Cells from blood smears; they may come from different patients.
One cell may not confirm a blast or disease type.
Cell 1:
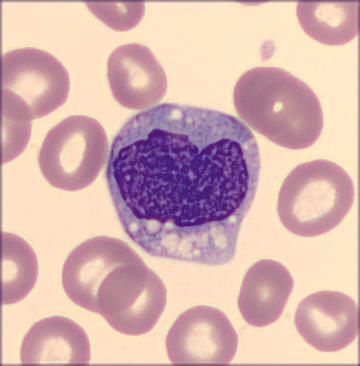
Monocyte.
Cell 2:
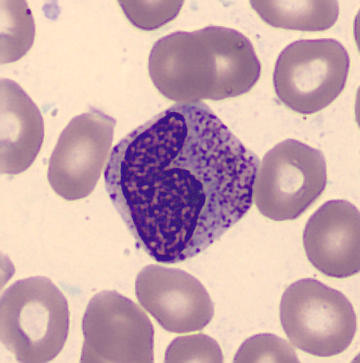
Metamyelocyte.
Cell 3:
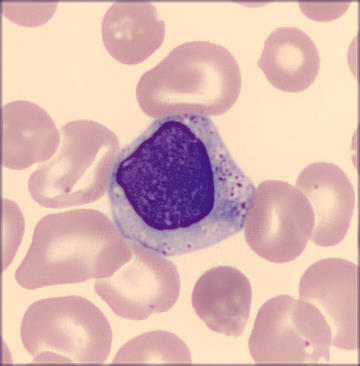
Large granular lymphocyte.
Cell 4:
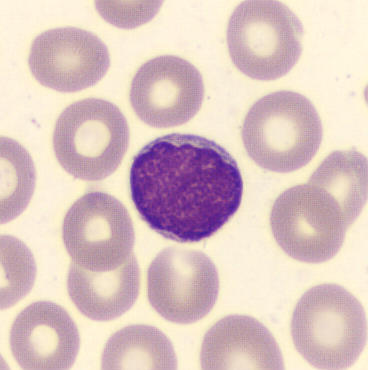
Mantle cell lymphoma cell.
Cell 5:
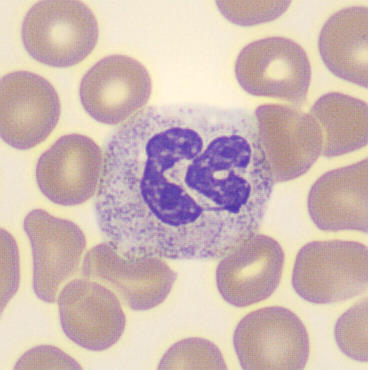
Neutrophil.
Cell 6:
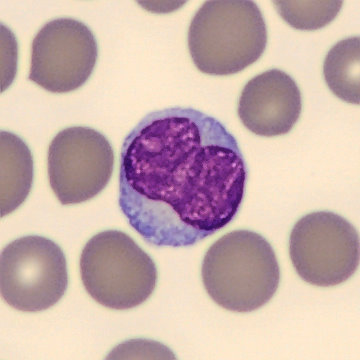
Follicular lymphoma cell.
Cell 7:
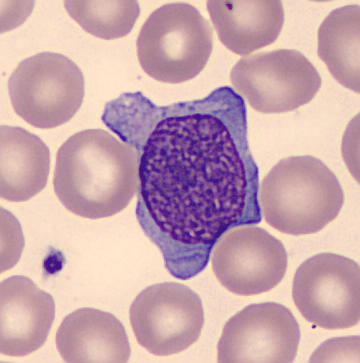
Hyperbasophilic/activated lymphocyte.
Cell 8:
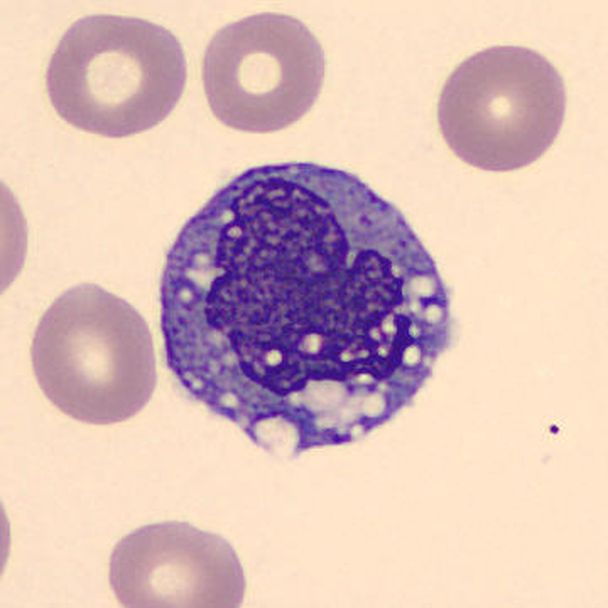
Monocyte.